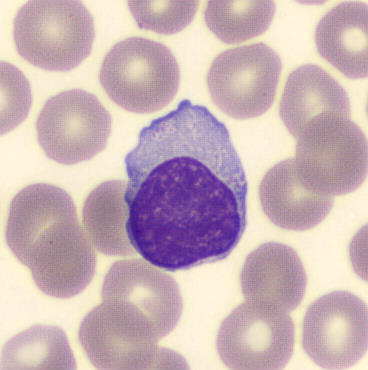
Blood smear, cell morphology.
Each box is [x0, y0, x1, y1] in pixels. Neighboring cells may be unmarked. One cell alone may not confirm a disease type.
Hyperbasophilic/activated lymphocyte: [123, 100, 251, 271]